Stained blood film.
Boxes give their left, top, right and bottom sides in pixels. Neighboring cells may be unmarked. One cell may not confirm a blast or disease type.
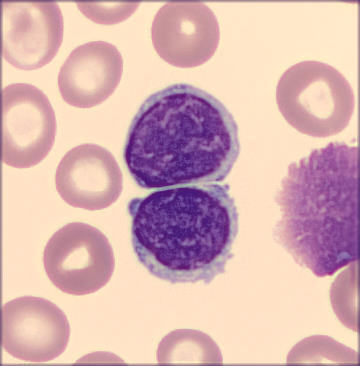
3 cells are marked: chronic lymphocytic leukemia cell (2) and lysed cell (1).
Chronic lymphocytic leukemia cell: left=123, top=81, right=240, bottom=191
Chronic lymphocytic leukemia cell: left=126, top=183, right=239, bottom=285
Lysed cell: left=277, top=111, right=360, bottom=248